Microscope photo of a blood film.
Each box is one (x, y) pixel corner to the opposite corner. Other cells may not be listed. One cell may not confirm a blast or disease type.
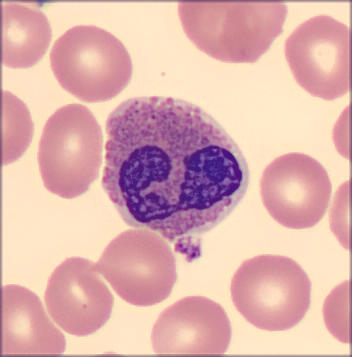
(100, 95) to (248, 245): eosinophil